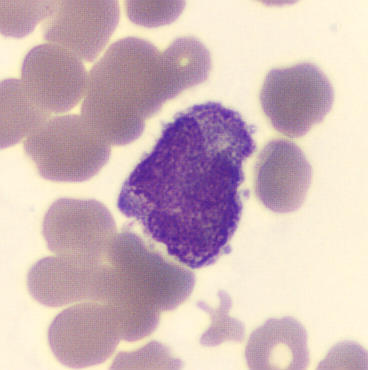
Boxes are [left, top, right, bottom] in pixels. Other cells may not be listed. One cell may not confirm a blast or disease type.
Blood smear, cell morphology.
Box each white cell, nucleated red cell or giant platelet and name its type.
Acute promyelocytic leukemia (AML-M3) cell: [117, 101, 256, 269]